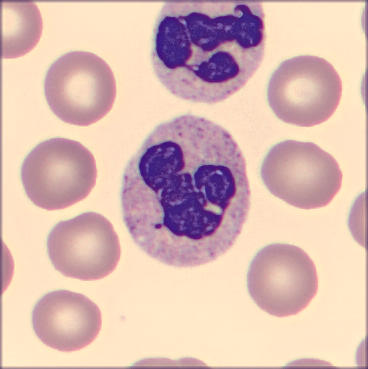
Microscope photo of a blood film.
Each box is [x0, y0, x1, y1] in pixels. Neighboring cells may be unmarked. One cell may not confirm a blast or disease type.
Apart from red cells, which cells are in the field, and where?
Neutrophil: [117, 115, 252, 269]
Neutrophil: [150, 0, 266, 105]